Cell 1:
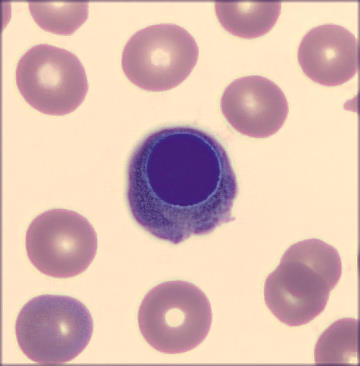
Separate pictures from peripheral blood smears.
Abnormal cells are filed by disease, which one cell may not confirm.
Erythroblast.
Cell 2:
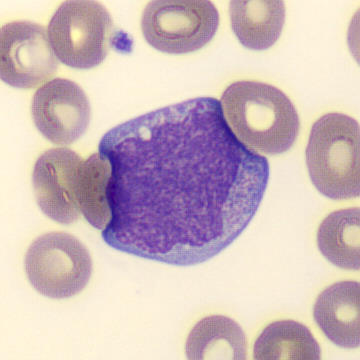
Acute promyelocytic leukemia (AML-M3) cell.